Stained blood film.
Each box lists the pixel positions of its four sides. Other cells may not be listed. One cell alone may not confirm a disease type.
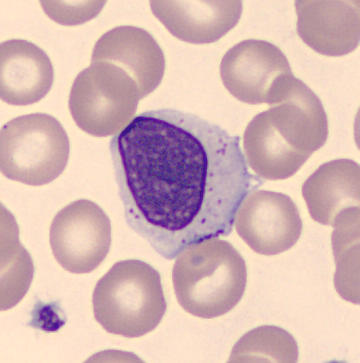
left=109, top=106, right=248, bottom=259: large granular lymphocyte